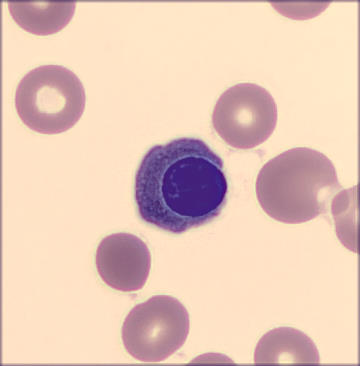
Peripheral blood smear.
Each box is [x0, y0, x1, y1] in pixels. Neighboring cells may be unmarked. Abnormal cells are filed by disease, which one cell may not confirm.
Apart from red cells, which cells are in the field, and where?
Erythroblast: [131, 135, 228, 235]